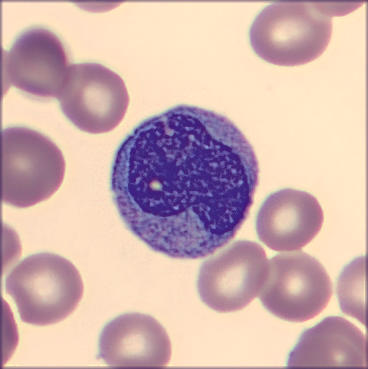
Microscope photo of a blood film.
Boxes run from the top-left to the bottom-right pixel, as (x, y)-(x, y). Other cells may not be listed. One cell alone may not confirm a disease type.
Monocyte: (106, 102)-(260, 259)